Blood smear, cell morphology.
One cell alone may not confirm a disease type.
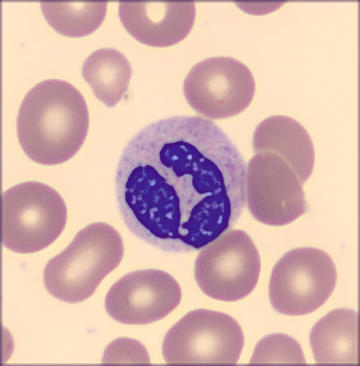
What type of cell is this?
This is a neutrophil.